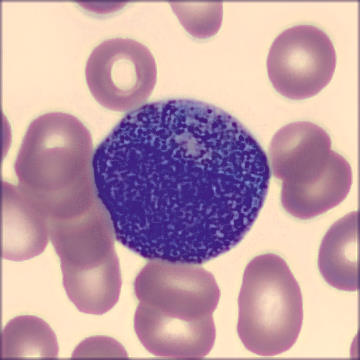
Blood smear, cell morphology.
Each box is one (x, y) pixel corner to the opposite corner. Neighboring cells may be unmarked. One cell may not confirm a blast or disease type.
Promyelocyte: (90, 95) to (272, 266)